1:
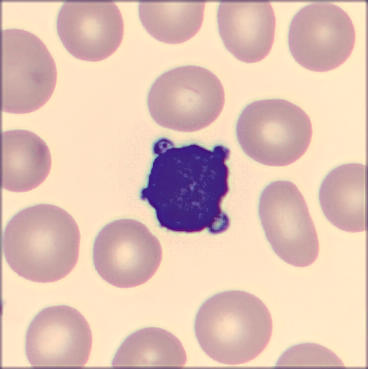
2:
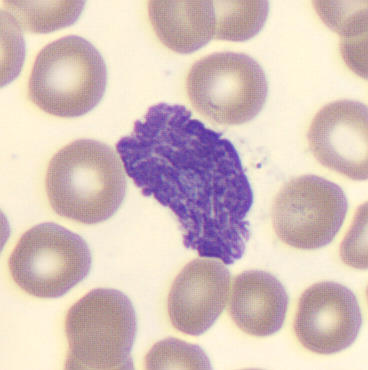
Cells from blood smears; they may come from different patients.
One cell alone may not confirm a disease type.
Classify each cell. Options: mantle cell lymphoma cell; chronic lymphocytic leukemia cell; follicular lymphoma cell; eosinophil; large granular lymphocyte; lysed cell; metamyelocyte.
1: chronic lymphocytic leukemia cell
2: lysed cell